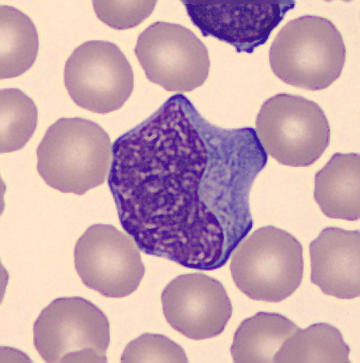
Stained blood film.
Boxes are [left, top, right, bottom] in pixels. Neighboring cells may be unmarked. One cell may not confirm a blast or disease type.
Hyperbasophilic/activated lymphocyte: [103, 90, 267, 273]